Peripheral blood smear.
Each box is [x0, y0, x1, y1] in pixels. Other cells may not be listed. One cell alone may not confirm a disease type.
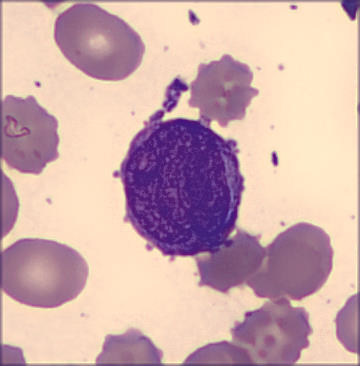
Acute promyelocytic leukemia (AML-M3) cell: [119, 117, 245, 258]